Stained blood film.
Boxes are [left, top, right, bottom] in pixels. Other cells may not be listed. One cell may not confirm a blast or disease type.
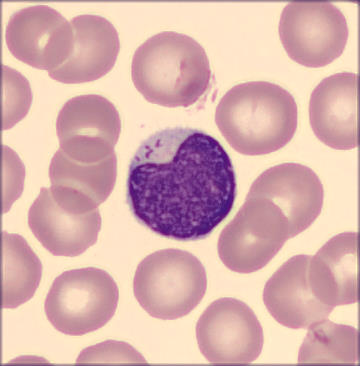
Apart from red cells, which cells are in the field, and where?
Large granular lymphocyte: [125, 125, 237, 241]